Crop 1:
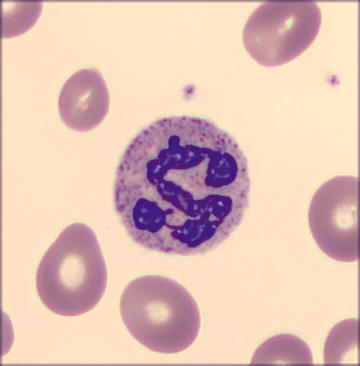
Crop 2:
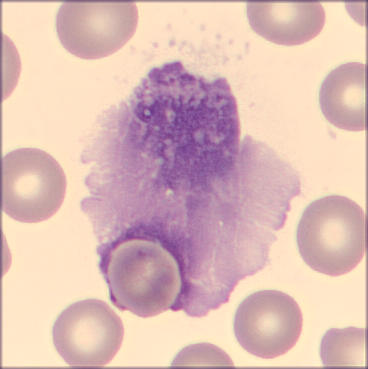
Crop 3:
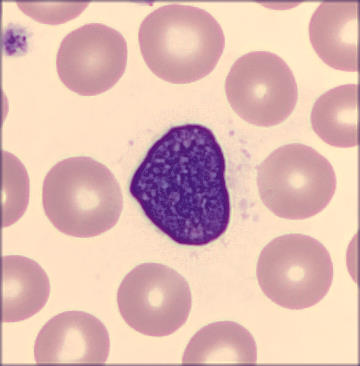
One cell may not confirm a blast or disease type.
Stained blood films; one typed cell per picture, not always from one patient.
Crop 1: neutrophil
Crop 2: lysed cell
Crop 3: lysed cell